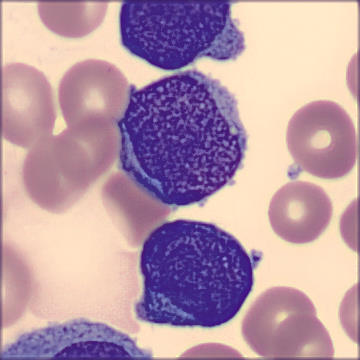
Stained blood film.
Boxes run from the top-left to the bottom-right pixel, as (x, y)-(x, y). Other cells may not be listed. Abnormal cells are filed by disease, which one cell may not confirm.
Acute promyelocytic leukemia (AML-M3) cell: (96, 0)-(262, 62)
Acute promyelocytic leukemia (AML-M3) cell: (117, 69)-(250, 206)
Acute promyelocytic leukemia (AML-M3) cell: (135, 216)-(253, 330)
3 cells are marked: acute promyelocytic leukemia (AML-M3) cell (3).